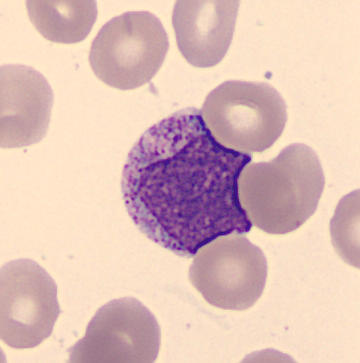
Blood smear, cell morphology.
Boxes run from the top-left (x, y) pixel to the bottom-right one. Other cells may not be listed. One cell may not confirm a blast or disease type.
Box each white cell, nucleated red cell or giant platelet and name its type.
Myelocyte: (119, 107) to (255, 258)